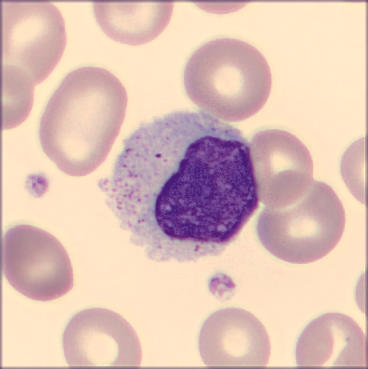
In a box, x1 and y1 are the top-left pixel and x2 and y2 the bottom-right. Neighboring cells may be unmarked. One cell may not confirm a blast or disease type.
Peripheral blood smear.
x1=105 y1=109 x2=259 y2=264: large granular lymphocyte